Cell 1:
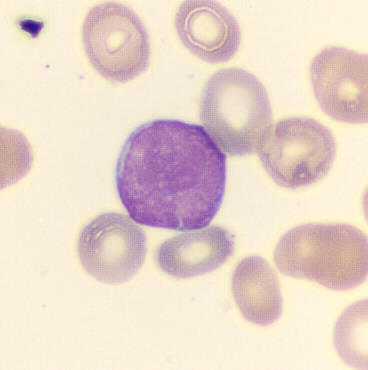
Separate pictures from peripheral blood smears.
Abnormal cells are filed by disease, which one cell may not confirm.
Lymphoblast.
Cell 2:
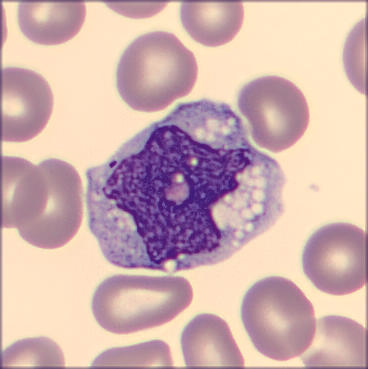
Monocyte.
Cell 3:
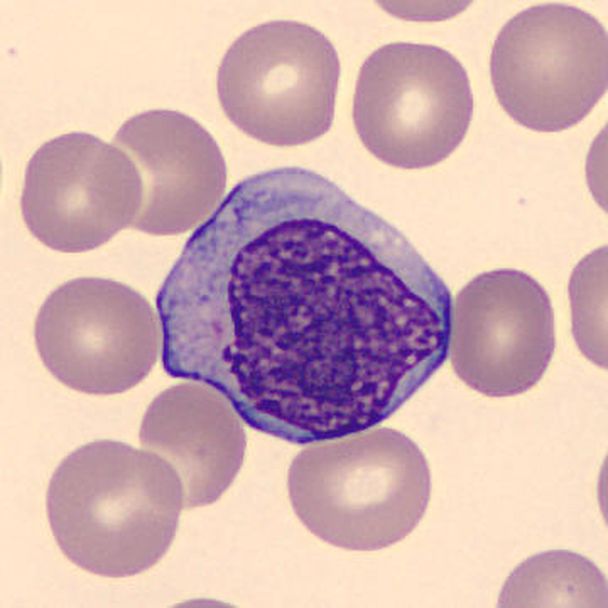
Marginal zone lymphoma cell.
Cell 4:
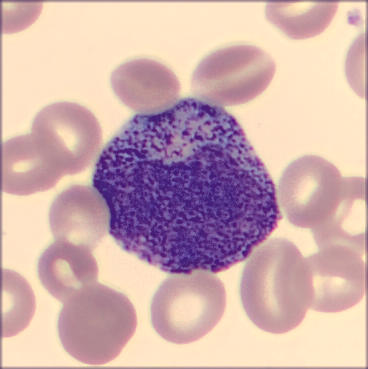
Myelocyte.